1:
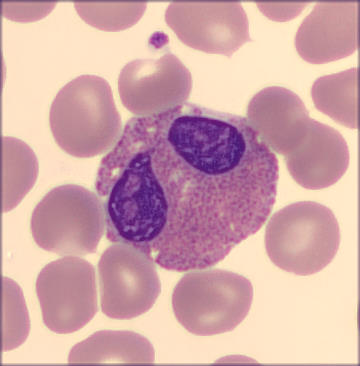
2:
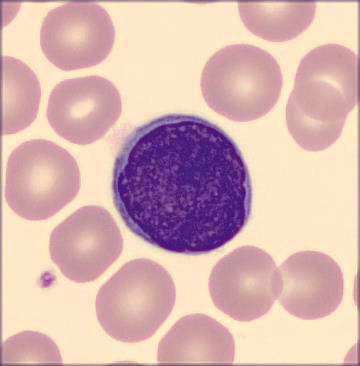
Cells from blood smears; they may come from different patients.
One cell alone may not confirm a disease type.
1: eosinophil
2: Sézary cell